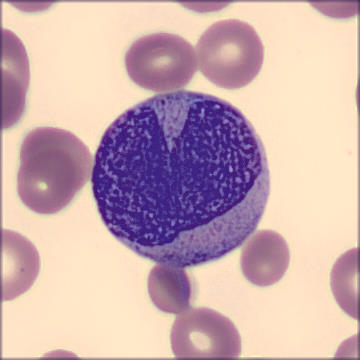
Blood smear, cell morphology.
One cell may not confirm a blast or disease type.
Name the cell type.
Acute promyelocytic leukemia (AML-M3) cell.